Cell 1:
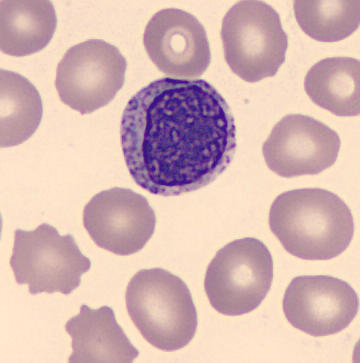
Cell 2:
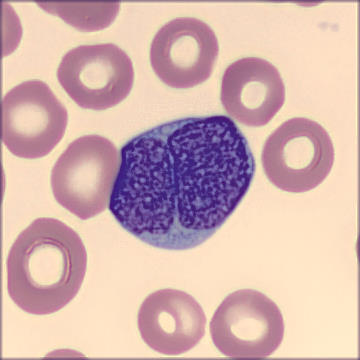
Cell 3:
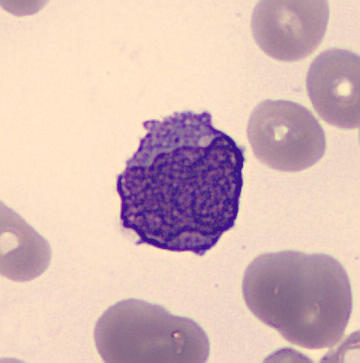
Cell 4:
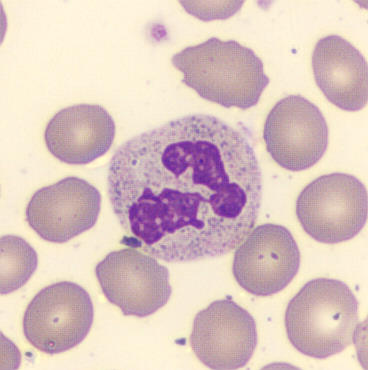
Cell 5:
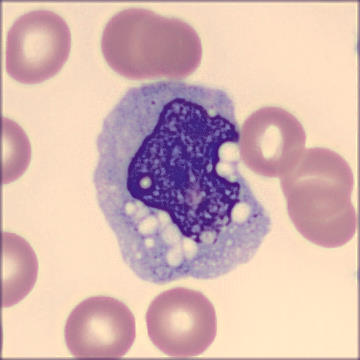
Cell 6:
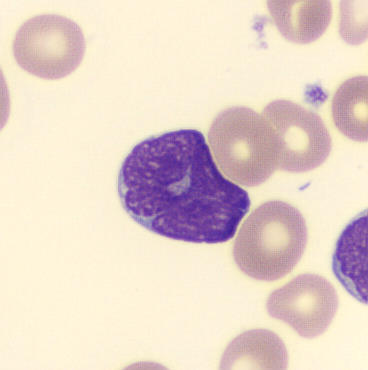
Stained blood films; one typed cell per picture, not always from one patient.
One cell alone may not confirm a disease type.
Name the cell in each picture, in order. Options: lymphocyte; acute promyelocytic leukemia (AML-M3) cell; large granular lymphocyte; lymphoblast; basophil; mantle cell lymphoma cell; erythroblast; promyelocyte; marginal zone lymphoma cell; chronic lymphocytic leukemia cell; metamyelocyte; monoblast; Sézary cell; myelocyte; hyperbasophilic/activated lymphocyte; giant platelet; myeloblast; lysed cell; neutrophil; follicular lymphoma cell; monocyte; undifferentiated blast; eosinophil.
Cell 1: myelocyte
Cell 2: undifferentiated blast
Cell 3: acute promyelocytic leukemia (AML-M3) cell
Cell 4: neutrophil
Cell 5: monocyte
Cell 6: mantle cell lymphoma cell